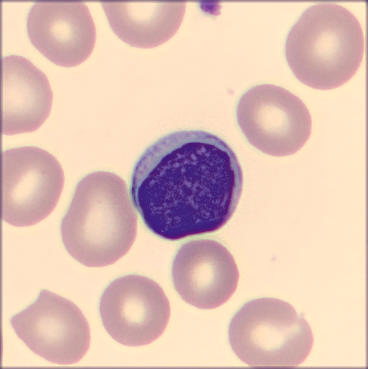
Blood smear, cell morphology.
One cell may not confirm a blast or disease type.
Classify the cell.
Chronic lymphocytic leukemia cell.